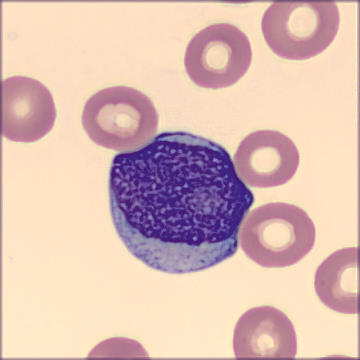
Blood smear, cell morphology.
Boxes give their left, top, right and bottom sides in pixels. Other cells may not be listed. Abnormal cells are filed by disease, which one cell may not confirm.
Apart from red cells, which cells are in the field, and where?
Undifferentiated blast: left=105, top=129, right=254, bottom=276